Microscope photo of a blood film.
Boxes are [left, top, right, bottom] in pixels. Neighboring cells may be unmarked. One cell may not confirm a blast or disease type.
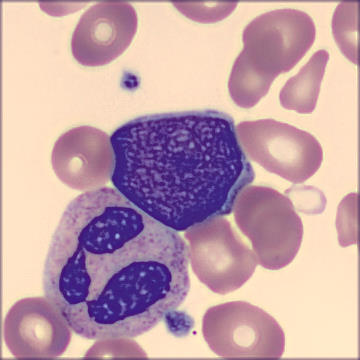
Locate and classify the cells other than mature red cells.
Neutrophil: [25, 185, 181, 332]
Undifferentiated blast: [108, 107, 251, 232]